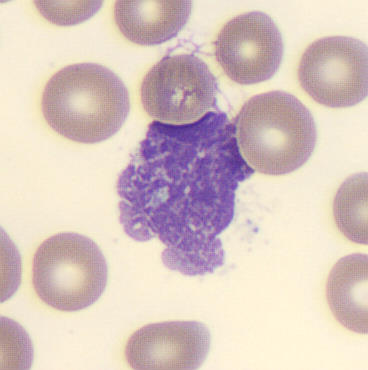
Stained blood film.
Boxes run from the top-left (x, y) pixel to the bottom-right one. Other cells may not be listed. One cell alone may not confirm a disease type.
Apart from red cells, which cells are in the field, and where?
Lysed cell: (112, 105) to (253, 277)